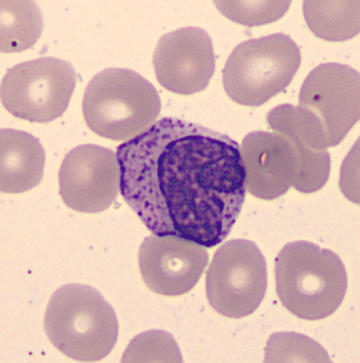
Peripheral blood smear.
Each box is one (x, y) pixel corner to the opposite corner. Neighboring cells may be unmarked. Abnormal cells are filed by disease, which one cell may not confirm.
Metamyelocyte: (115, 113) to (248, 248)